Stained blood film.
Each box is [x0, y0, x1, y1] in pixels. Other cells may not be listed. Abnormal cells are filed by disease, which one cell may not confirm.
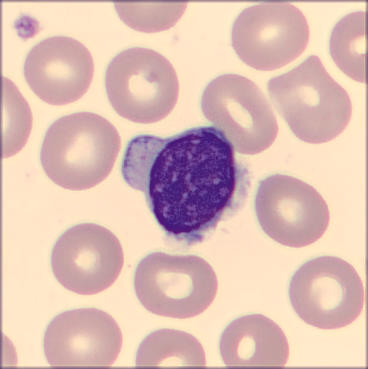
Chronic lymphocytic leukemia cell: [130, 123, 247, 247]